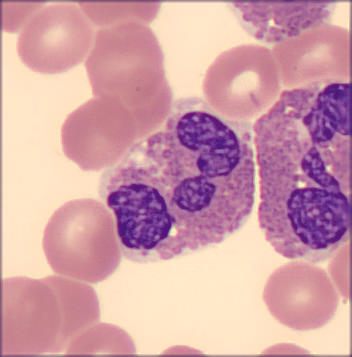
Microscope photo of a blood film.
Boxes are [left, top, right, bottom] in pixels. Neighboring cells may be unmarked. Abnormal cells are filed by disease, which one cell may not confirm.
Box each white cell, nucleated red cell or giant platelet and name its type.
Eosinophil: [101, 96, 259, 264]
Eosinophil: [252, 81, 351, 263]